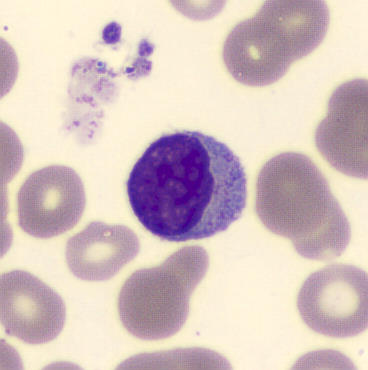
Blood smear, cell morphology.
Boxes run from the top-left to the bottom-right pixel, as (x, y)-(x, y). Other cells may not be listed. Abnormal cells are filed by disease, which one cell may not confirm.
Large granular lymphocyte: (124, 126)-(249, 244)